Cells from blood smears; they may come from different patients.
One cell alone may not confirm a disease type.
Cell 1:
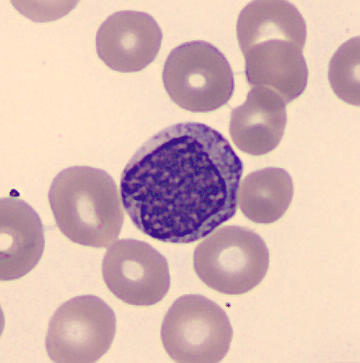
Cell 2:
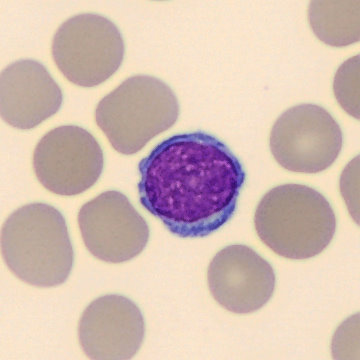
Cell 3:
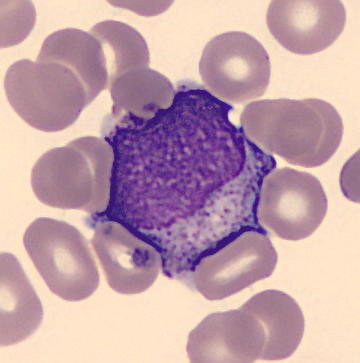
Cell 1: myelocyte
Cell 2: lymphocyte
Cell 3: large granular lymphocyte